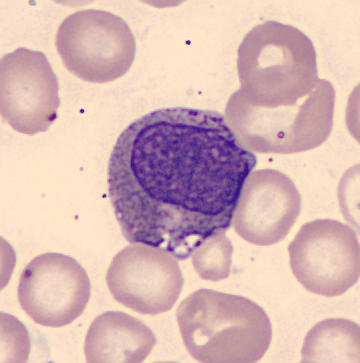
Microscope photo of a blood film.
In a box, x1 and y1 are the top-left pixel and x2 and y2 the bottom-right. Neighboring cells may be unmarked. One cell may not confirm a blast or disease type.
Myelocyte: x1=105 y1=106 x2=255 y2=259